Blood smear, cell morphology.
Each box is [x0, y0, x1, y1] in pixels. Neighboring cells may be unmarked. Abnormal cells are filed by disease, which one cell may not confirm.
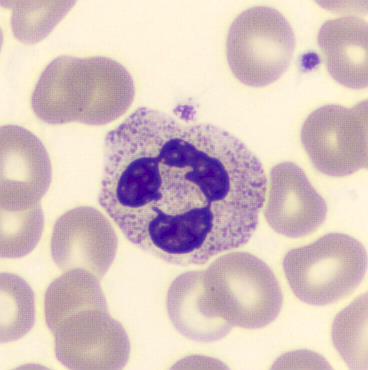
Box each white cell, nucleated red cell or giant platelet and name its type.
Neutrophil: [97, 105, 266, 269]